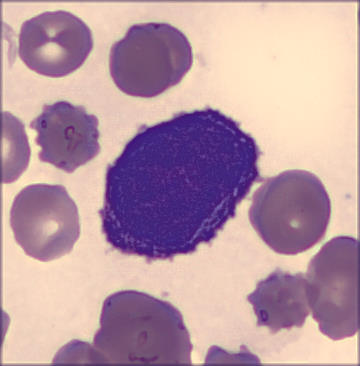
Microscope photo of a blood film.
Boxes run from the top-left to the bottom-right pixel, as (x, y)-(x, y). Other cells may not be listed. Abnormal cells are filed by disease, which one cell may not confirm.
(98, 108)-(261, 261): acute promyelocytic leukemia (AML-M3) cell